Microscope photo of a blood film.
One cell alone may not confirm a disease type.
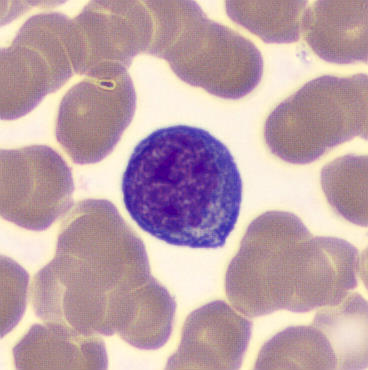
The cell is a hyperbasophilic/activated lymphocyte.